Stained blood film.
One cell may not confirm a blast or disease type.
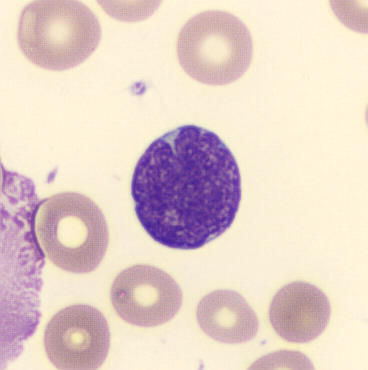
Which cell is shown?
This is a mantle cell lymphoma cell.